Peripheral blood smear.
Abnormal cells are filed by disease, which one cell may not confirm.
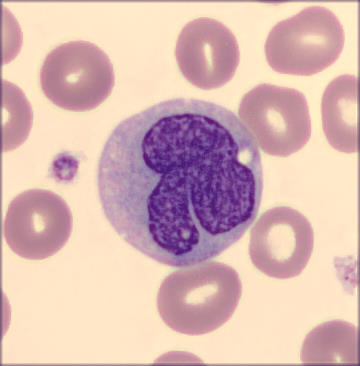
Monocyte.